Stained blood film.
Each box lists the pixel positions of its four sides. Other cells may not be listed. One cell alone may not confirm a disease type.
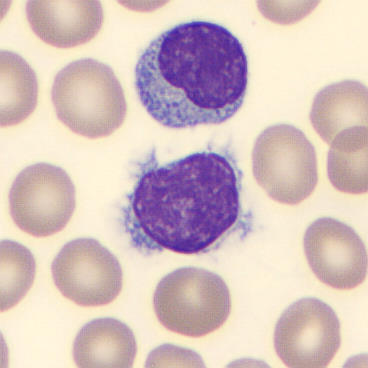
left=131, top=14, right=253, bottom=132: lymphocyte